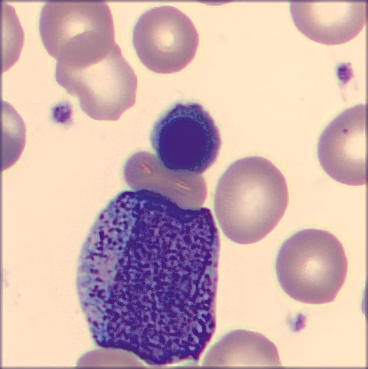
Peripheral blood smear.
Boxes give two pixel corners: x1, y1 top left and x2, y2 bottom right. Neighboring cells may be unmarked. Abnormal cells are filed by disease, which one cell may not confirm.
Promyelocyte: x1=73 y1=183 x2=219 y2=365
Erythroblast: x1=122 y1=96 x2=233 y2=156